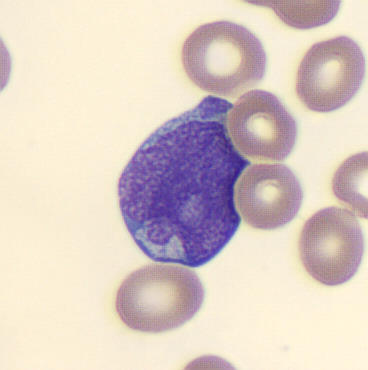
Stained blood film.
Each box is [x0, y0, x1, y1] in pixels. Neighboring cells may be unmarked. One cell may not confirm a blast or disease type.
[114, 89, 253, 273]: myeloblast